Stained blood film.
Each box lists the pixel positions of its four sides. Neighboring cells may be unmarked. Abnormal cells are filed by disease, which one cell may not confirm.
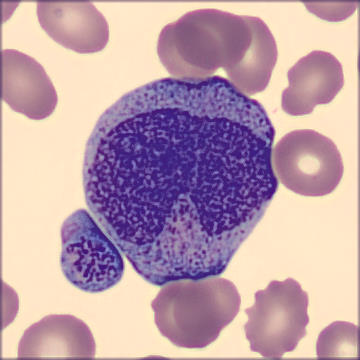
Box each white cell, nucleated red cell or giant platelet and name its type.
Acute promyelocytic leukemia (AML-M3) cell: left=80, top=71, right=281, bottom=283